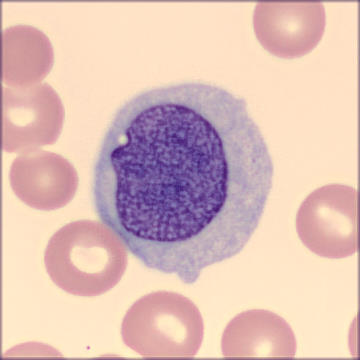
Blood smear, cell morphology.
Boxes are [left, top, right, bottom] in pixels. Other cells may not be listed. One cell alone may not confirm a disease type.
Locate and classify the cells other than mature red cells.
Monoblast: [93, 80, 271, 284]